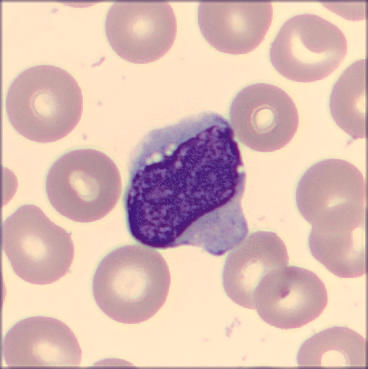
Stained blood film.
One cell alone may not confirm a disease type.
Classified as a chronic lymphocytic leukemia cell.